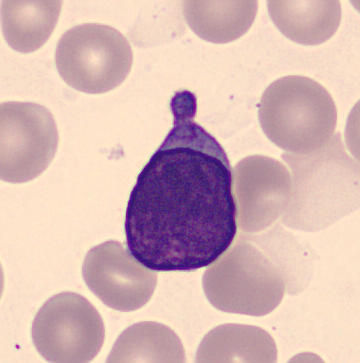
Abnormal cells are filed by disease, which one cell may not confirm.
Peripheral blood smear.
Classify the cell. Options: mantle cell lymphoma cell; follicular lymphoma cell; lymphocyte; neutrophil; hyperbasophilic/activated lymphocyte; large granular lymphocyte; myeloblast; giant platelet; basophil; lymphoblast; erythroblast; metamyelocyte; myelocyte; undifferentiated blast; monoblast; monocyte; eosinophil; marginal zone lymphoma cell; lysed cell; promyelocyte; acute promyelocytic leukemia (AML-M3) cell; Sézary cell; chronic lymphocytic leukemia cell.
Sézary cell.